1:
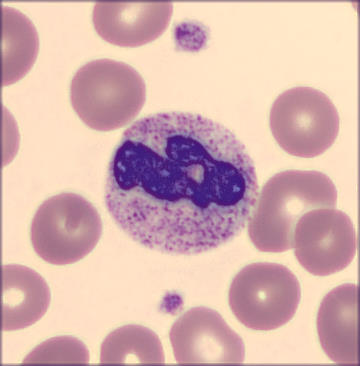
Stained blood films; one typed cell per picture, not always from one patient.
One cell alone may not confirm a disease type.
Neutrophil.
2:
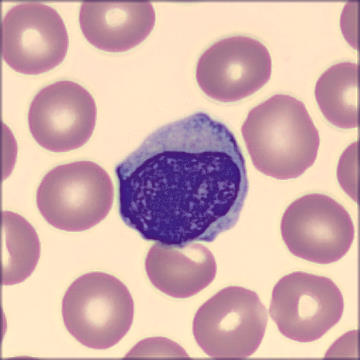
Chronic lymphocytic leukemia cell.
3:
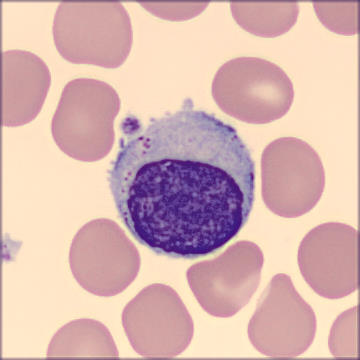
Large granular lymphocyte.